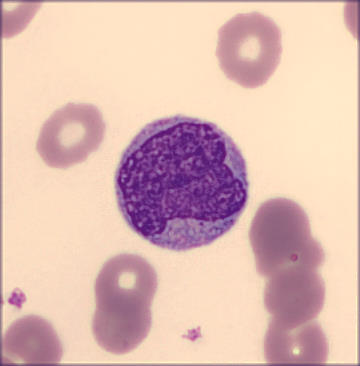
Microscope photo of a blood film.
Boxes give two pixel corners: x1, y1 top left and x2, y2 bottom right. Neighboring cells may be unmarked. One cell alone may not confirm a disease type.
x1=112 y1=113 x2=251 y2=254: monocyte